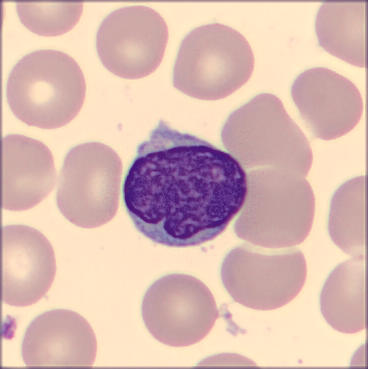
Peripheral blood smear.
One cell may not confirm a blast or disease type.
Chronic lymphocytic leukemia cell.